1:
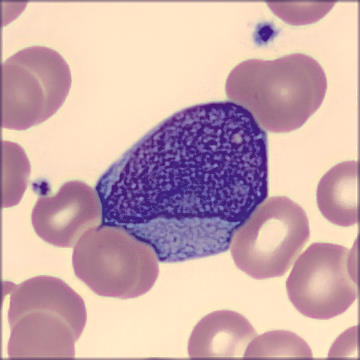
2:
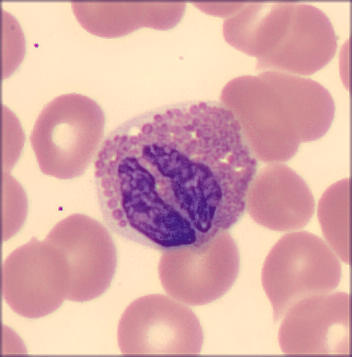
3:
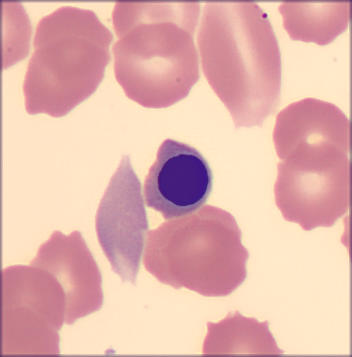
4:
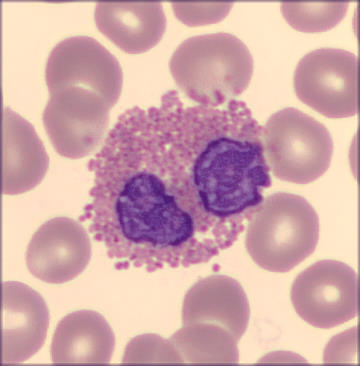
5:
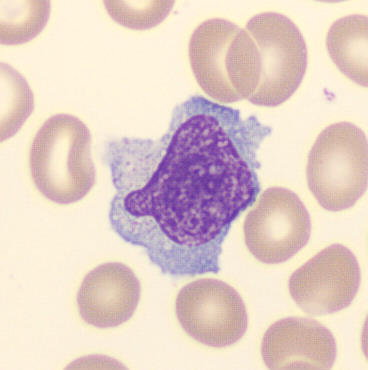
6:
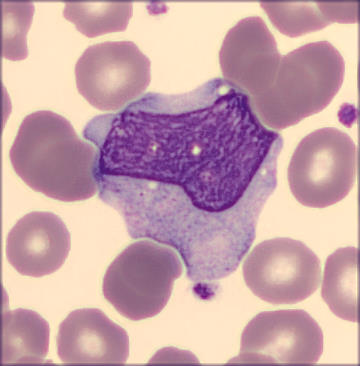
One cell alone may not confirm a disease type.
Cells from blood smears; they may come from different patients.
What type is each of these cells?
1: myeloblast
2: eosinophil
3: erythroblast
4: eosinophil
5: hyperbasophilic/activated lymphocyte
6: monocyte